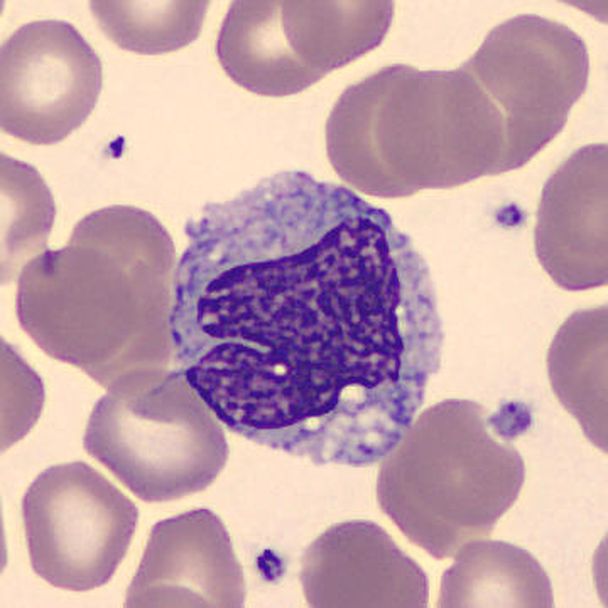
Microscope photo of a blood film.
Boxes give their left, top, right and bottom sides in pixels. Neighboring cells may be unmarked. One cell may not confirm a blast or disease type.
Monocyte: left=167, top=168, right=445, bottom=469